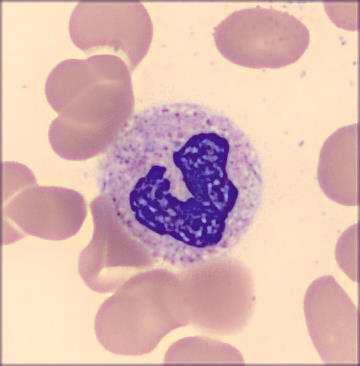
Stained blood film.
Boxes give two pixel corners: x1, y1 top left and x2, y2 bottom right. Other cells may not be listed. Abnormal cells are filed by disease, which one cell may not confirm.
x1=92 y1=100 x2=265 y2=269: neutrophil